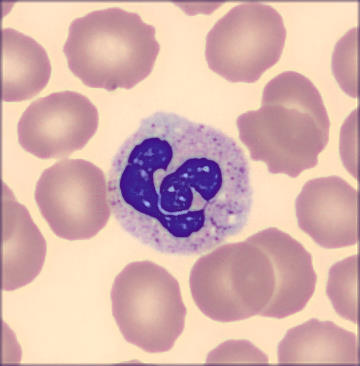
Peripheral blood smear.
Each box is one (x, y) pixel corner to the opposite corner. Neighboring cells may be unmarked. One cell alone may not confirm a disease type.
(104, 110) to (251, 258): neutrophil